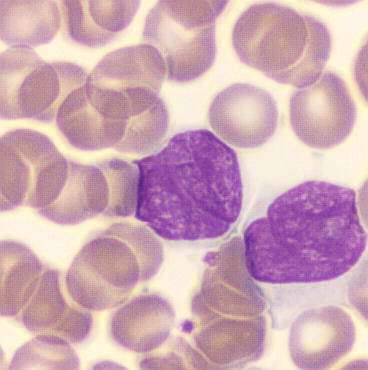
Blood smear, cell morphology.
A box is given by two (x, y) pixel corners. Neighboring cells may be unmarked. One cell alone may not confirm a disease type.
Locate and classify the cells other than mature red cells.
Sézary cell: (133, 126)-(246, 244)
Sézary cell: (243, 175)-(363, 284)